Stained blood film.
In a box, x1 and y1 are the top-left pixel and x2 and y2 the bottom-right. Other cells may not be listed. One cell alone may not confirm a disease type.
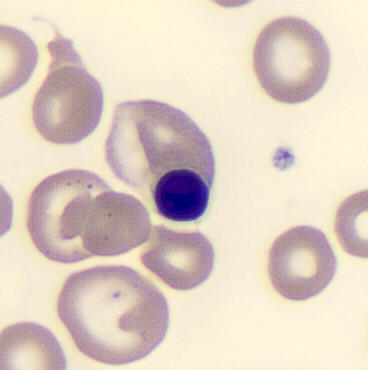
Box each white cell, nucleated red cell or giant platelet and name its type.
Erythroblast: x1=108 y1=97 x2=218 y2=221